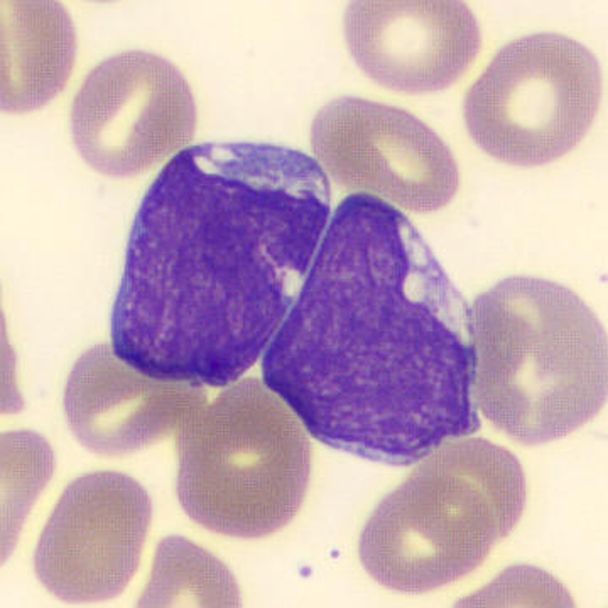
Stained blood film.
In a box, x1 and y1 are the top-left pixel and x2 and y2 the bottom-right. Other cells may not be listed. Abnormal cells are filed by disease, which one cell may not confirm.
x1=103 y1=132 x2=334 y2=392: myeloblast
x1=260 y1=189 x2=489 y2=472: myeloblast